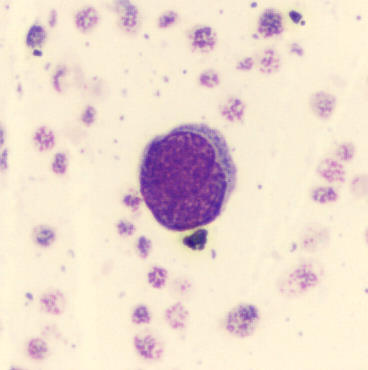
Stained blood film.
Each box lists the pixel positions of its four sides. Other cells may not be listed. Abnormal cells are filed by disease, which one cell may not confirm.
Sézary cell: left=137, top=119, right=239, bottom=232